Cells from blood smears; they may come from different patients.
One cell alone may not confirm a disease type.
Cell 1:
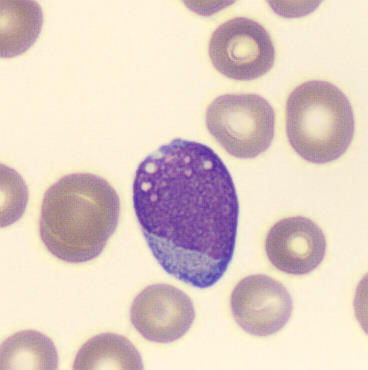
Undifferentiated blast.
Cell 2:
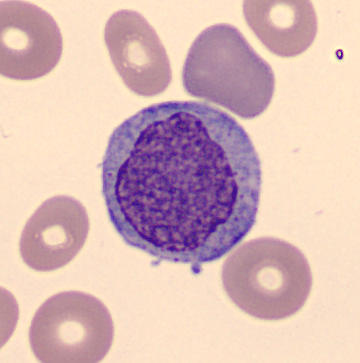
Monoblast.